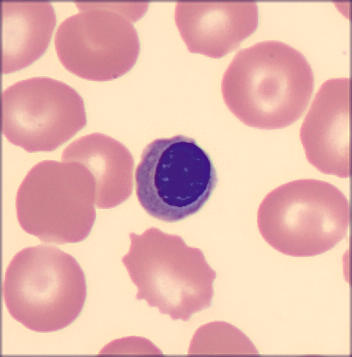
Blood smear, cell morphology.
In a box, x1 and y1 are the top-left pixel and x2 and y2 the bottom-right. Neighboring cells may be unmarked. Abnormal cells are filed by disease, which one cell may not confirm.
x1=135 y1=132 x2=217 y2=222: erythroblast